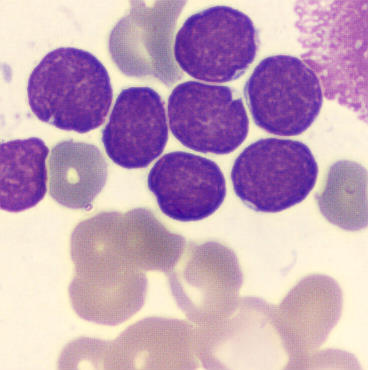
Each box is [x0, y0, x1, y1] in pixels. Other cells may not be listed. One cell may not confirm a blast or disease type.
Blood smear, cell morphology.
7 cells are marked: follicular lymphoma cell (7).
Follicular lymphoma cell: [25, 45, 114, 132]
Follicular lymphoma cell: [101, 82, 168, 168]
Follicular lymphoma cell: [136, 140, 206, 217]
Follicular lymphoma cell: [171, 4, 259, 82]
Follicular lymphoma cell: [172, 92, 237, 150]
Follicular lymphoma cell: [229, 135, 317, 215]
Follicular lymphoma cell: [296, 0, 359, 128]